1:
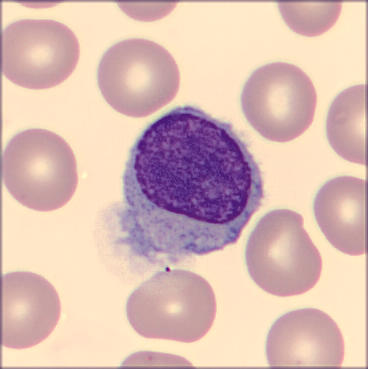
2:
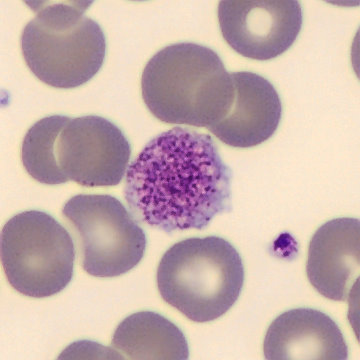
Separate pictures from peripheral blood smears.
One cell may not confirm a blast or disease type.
1: marginal zone lymphoma cell
2: giant platelet